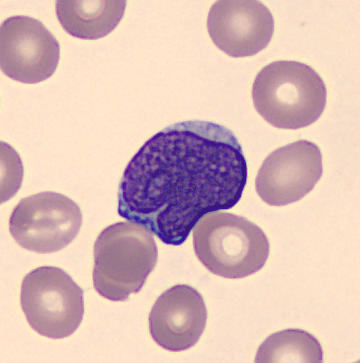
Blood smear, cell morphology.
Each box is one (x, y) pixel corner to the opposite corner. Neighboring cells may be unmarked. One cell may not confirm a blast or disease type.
Lymphoblast: (115, 116) to (249, 245)